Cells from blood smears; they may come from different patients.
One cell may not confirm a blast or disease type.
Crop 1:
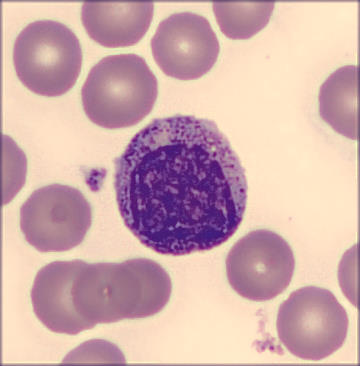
Myelocyte.
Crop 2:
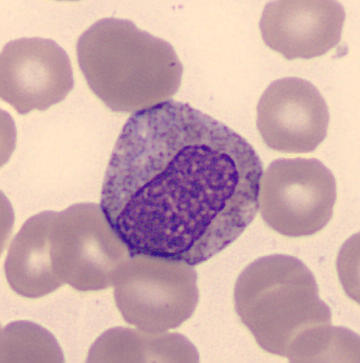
Myelocyte.